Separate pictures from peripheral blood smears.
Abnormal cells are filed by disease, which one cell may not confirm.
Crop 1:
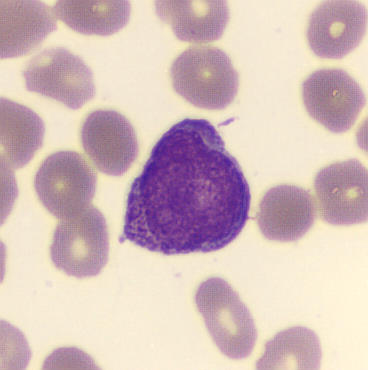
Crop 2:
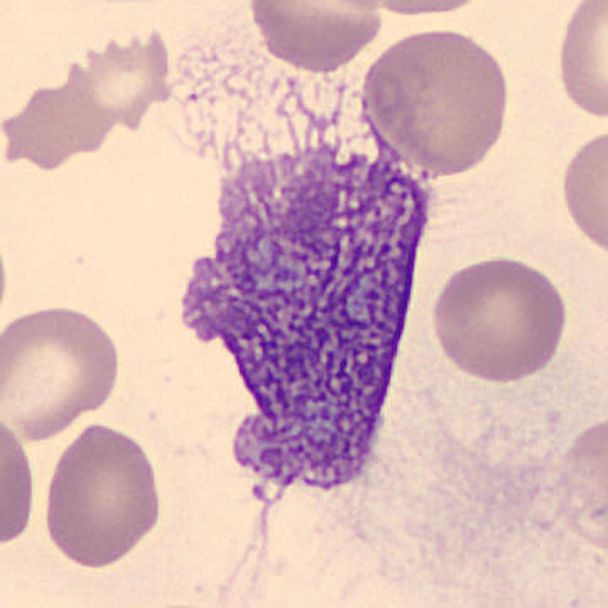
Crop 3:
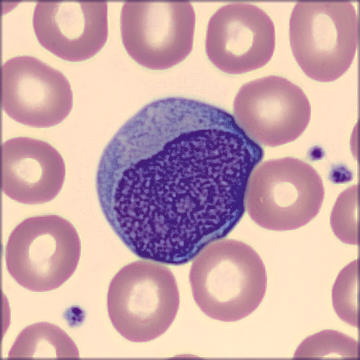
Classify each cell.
Crop 1: acute promyelocytic leukemia (AML-M3) cell
Crop 2: lysed cell
Crop 3: myeloblast